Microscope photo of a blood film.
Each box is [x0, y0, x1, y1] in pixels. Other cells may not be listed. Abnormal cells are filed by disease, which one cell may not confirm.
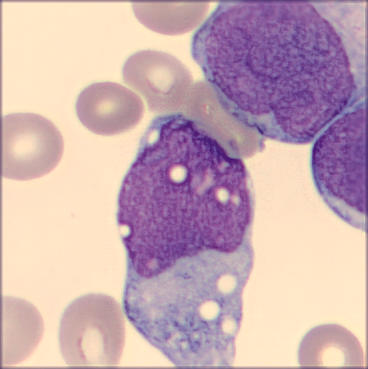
Monoblast: [113, 104, 257, 367]
Monoblast: [183, 0, 362, 133]